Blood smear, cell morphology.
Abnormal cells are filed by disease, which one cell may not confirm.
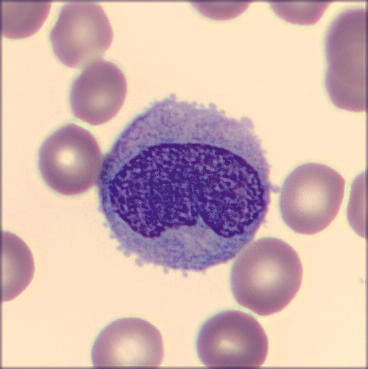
Monocyte.